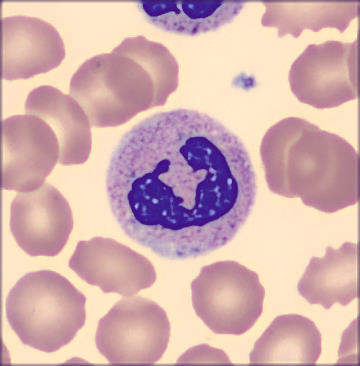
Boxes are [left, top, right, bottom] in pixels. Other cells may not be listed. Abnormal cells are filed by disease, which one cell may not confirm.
Microscope photo of a blood film.
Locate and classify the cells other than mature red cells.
Neutrophil: [104, 108, 257, 261]